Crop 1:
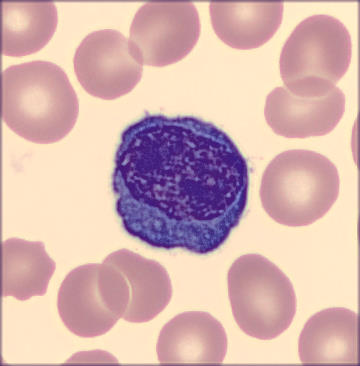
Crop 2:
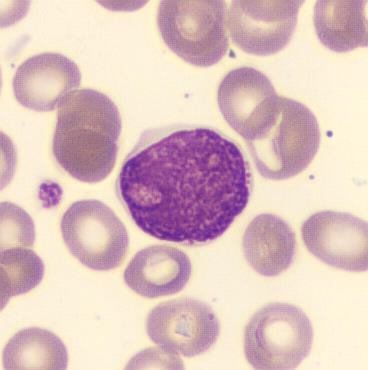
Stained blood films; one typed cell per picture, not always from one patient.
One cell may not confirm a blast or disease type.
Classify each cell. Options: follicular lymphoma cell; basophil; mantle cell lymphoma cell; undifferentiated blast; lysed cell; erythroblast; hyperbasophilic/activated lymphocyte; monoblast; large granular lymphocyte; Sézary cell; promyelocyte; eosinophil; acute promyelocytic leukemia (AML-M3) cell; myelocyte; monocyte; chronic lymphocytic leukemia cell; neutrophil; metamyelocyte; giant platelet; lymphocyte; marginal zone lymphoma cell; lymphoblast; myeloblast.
Crop 1: hyperbasophilic/activated lymphocyte
Crop 2: lymphoblast